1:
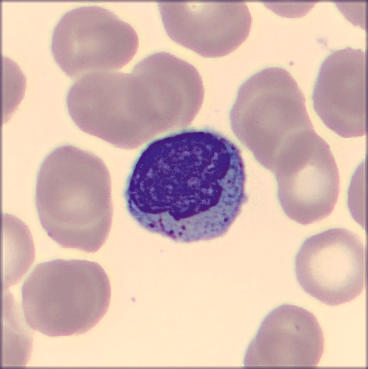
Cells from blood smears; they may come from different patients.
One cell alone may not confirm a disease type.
Large granular lymphocyte.
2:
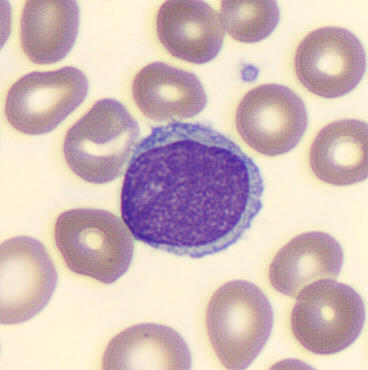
Mantle cell lymphoma cell.
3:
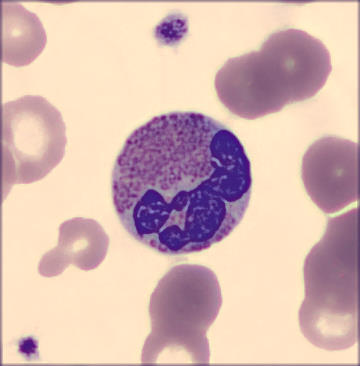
Eosinophil.